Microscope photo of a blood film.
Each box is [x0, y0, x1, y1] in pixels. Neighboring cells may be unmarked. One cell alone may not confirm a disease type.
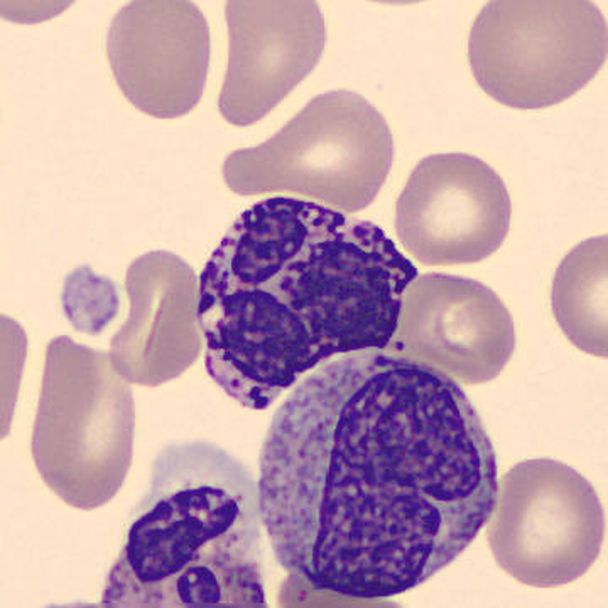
Basophil: [197, 191, 410, 415]
Monocyte: [256, 364, 468, 596]